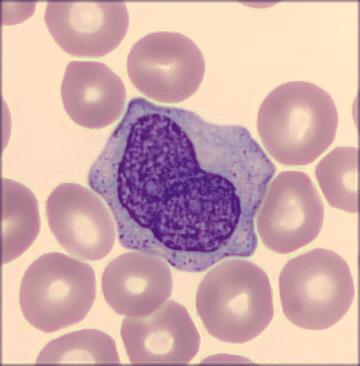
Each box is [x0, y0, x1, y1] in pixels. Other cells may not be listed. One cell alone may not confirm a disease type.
Stained blood film.
Monocyte: [84, 98, 275, 274]